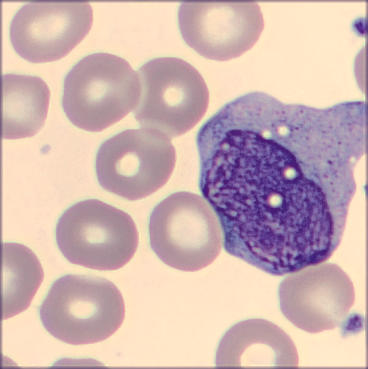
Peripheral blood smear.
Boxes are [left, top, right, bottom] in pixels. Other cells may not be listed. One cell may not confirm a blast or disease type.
[194, 90, 361, 277]: monocyte